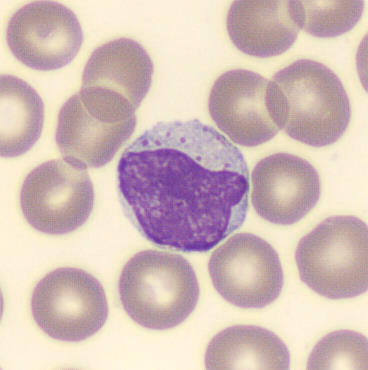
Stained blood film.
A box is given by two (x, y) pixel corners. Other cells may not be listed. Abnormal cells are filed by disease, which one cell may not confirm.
Large granular lymphocyte: (113, 117)-(251, 254)